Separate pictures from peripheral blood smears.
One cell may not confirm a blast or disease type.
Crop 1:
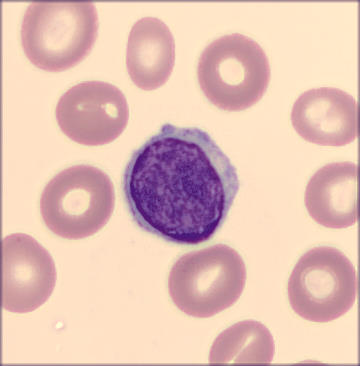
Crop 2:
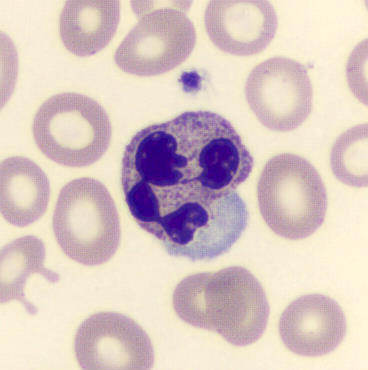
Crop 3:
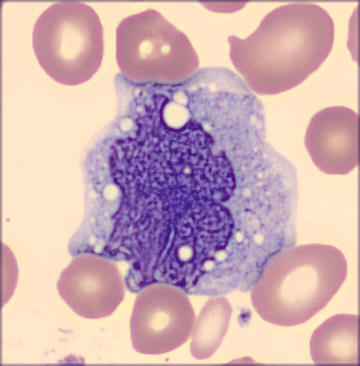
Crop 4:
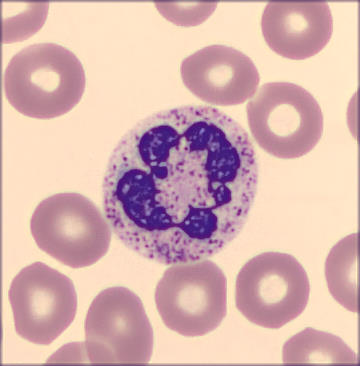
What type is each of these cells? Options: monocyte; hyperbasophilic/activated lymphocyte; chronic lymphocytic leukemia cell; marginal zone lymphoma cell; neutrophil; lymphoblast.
Crop 1: chronic lymphocytic leukemia cell
Crop 2: neutrophil
Crop 3: monocyte
Crop 4: neutrophil